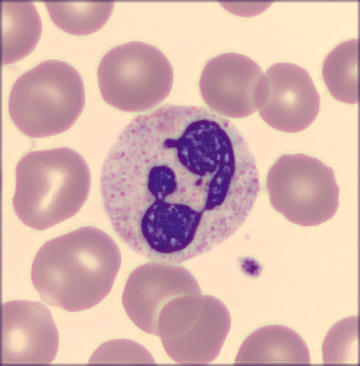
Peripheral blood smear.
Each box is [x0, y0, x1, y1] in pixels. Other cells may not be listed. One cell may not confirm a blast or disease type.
[98, 104, 257, 265]: neutrophil